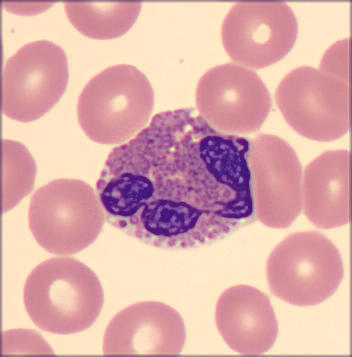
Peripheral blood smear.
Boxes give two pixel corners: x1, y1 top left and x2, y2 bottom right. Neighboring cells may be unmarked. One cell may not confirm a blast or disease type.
Eosinophil: x1=93 y1=106 x2=254 y2=254